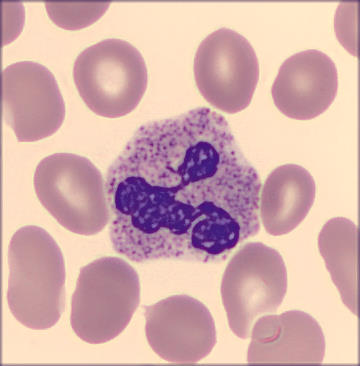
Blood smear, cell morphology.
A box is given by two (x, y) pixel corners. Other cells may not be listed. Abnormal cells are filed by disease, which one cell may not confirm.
(104, 107)-(262, 267): neutrophil